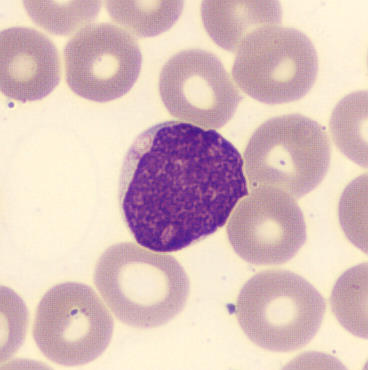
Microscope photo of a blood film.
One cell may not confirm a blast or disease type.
Myeloblast.